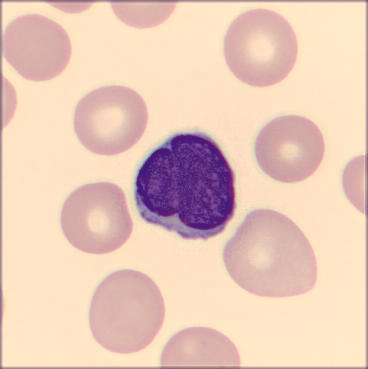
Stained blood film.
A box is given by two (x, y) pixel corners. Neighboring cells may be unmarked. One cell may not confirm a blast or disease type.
Sézary cell: (132, 127)-(237, 241)